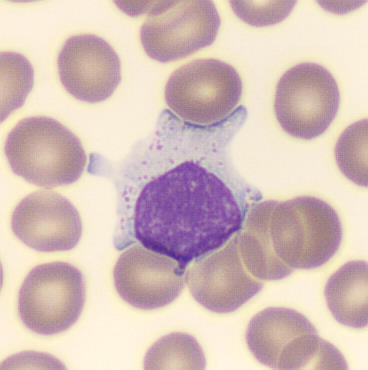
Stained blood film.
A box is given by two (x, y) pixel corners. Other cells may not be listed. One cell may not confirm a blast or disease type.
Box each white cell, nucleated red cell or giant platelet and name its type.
Large granular lymphocyte: (112, 107)-(252, 270)